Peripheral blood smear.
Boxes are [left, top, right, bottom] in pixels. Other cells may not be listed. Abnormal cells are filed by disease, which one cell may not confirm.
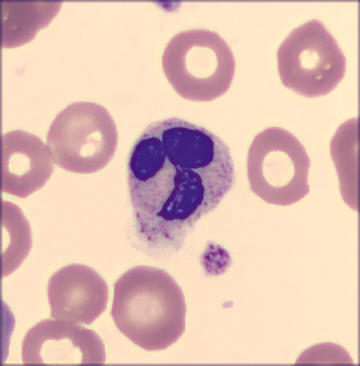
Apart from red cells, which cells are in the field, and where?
Neutrophil: [125, 115, 235, 256]